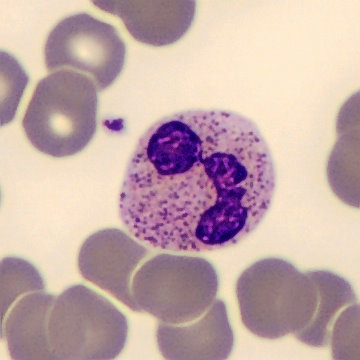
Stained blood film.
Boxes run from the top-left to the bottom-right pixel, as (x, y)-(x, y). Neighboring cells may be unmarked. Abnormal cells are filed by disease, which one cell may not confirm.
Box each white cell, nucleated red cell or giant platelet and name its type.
Neutrophil: (117, 104)-(277, 254)